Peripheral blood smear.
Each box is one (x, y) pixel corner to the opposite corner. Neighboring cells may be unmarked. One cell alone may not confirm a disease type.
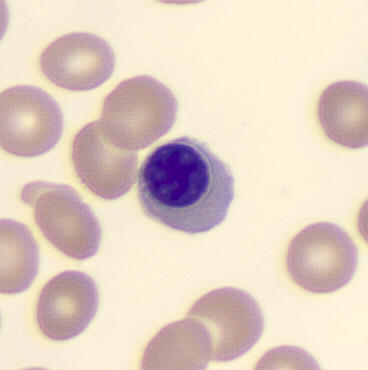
(137, 134) to (235, 235): erythroblast